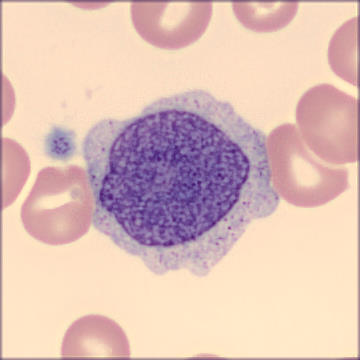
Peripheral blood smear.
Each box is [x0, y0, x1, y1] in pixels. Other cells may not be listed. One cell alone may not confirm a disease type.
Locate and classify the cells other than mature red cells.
Monoblast: [83, 87, 273, 280]